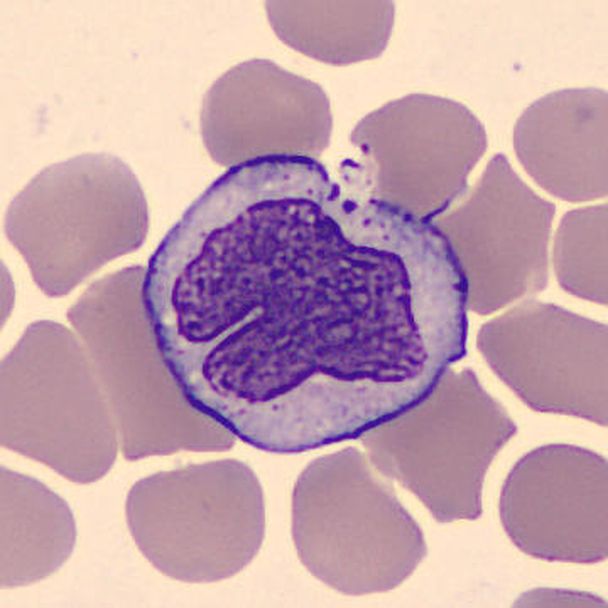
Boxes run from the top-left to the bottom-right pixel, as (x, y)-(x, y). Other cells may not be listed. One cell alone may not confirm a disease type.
Microscope photo of a blood film.
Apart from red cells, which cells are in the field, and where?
Monocyte: (139, 148)-(476, 459)